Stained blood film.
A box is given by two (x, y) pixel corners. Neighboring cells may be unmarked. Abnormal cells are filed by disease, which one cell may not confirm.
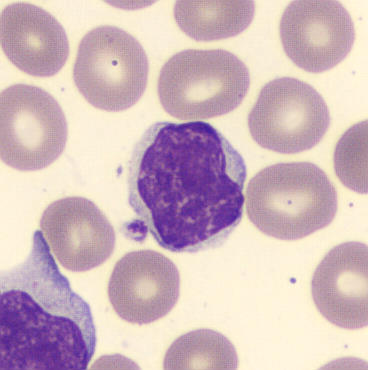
Chronic lymphocytic leukemia cell: (127, 118)-(248, 255)